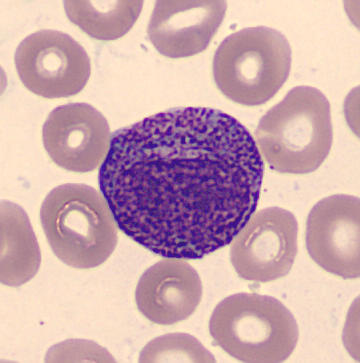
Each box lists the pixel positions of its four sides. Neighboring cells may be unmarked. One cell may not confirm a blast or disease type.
Blood smear, cell morphology.
left=95, top=104, right=265, bottom=260: promyelocyte